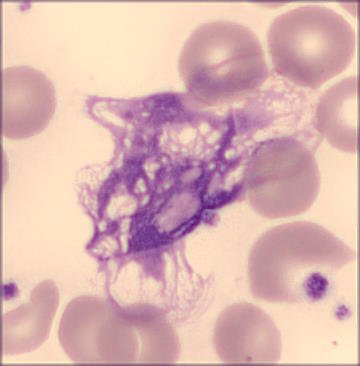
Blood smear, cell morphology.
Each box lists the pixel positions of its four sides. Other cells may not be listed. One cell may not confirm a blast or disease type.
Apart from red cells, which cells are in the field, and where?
Lysed cell: left=78, top=87, right=249, bottom=332